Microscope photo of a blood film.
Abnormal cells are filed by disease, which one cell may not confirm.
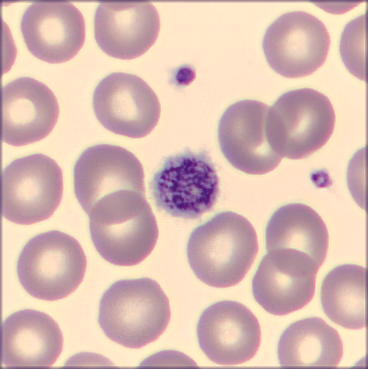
Giant platelet.